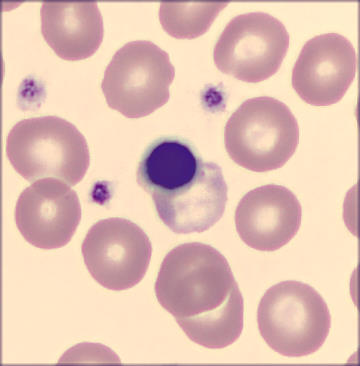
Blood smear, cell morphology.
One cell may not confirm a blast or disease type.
Cell type: erythroblast.